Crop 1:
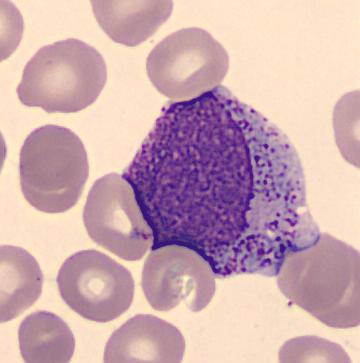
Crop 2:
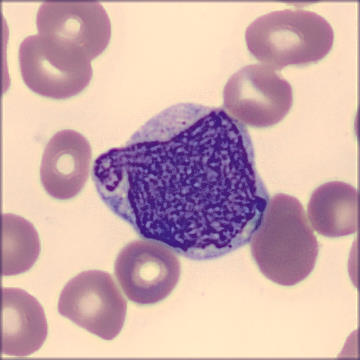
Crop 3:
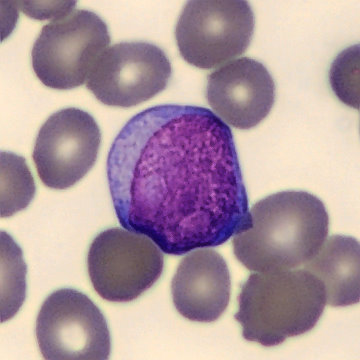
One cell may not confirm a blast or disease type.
Separate pictures from peripheral blood smears.
Crop 1: promyelocyte
Crop 2: acute promyelocytic leukemia (AML-M3) cell
Crop 3: undifferentiated blast